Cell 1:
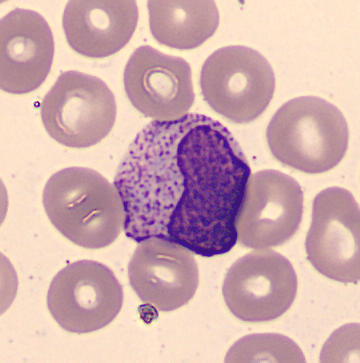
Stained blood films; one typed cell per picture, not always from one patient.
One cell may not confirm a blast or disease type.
Metamyelocyte.
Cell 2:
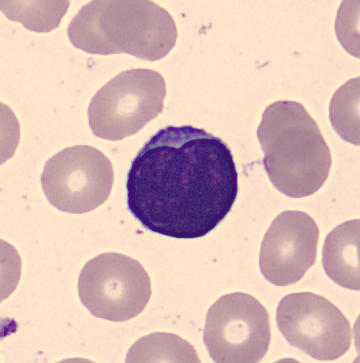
Sézary cell.
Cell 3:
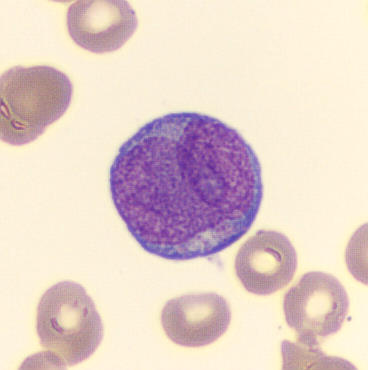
Acute promyelocytic leukemia (AML-M3) cell.
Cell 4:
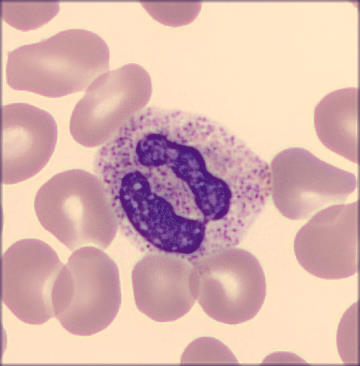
Neutrophil.
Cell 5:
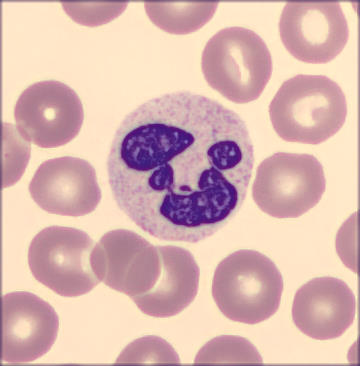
Neutrophil.
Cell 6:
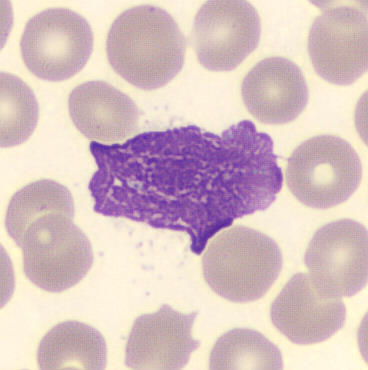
Lysed cell.